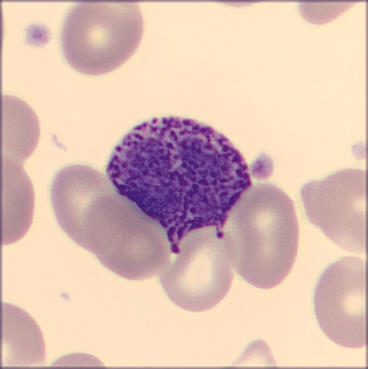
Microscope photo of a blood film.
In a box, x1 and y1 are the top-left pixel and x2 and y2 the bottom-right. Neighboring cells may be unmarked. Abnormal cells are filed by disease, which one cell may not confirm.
Basophil: x1=104 y1=113 x2=249 y2=244